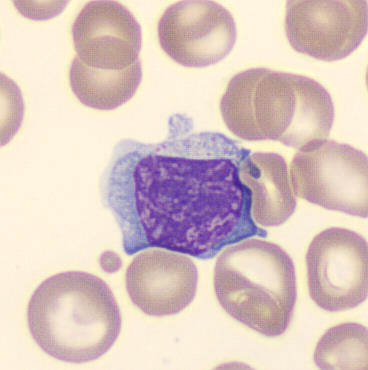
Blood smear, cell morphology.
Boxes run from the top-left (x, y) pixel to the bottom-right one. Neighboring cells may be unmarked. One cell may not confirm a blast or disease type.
Hyperbasophilic/activated lymphocyte: (98, 120) to (266, 262)